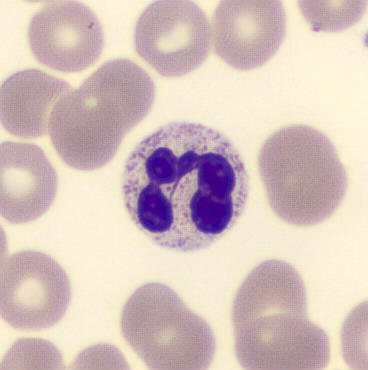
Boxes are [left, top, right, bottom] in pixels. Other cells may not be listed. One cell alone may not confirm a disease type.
Microscope photo of a blood film.
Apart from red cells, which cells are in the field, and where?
Neutrophil: [121, 119, 250, 254]